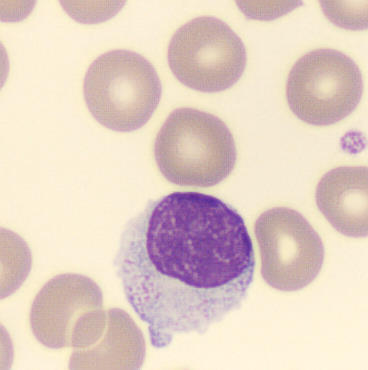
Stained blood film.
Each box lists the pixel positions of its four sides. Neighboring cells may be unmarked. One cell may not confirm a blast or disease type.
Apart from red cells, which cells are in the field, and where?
Large granular lymphocyte: left=114, top=189, right=258, bottom=345